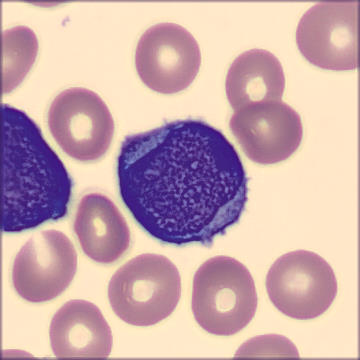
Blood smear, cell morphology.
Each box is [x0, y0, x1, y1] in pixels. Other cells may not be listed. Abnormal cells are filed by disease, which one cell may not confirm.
Acute promyelocytic leukemia (AML-M3) cell: [0, 88, 76, 225]
Acute promyelocytic leukemia (AML-M3) cell: [114, 116, 251, 250]